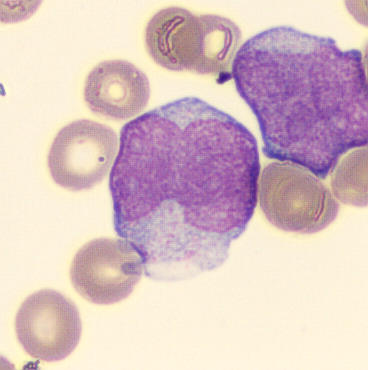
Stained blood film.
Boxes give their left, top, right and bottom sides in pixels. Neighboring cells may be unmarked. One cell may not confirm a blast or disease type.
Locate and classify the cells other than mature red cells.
Acute promyelocytic leukemia (AML-M3) cell: left=104, top=93, right=263, bottom=286
Acute promyelocytic leukemia (AML-M3) cell: left=234, top=24, right=367, bottom=177